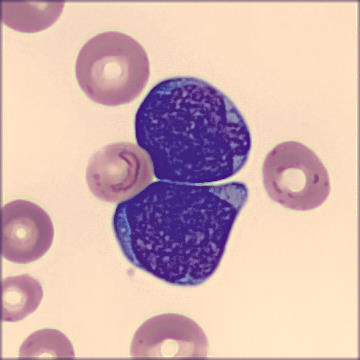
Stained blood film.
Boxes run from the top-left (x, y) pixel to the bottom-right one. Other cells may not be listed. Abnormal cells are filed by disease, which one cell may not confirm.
Lymphoblast: (111, 178) to (247, 289)
Lymphoblast: (132, 75) to (254, 183)